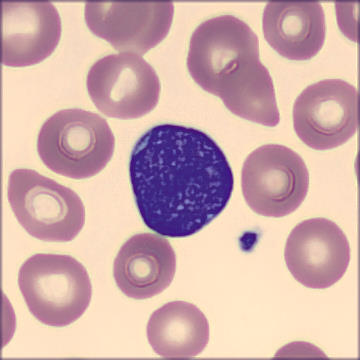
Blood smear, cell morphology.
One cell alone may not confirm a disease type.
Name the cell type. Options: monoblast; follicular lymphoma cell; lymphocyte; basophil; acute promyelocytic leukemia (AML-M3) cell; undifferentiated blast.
The cell is an undifferentiated blast.